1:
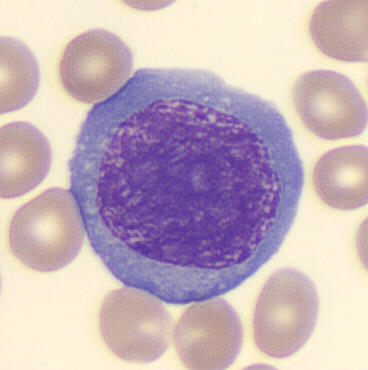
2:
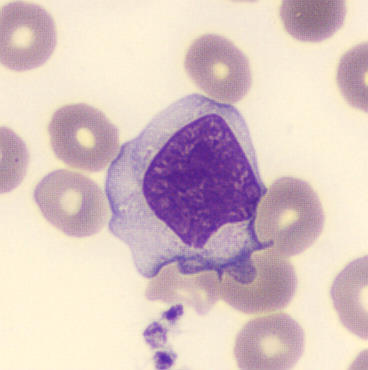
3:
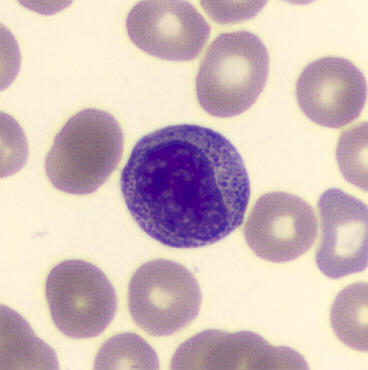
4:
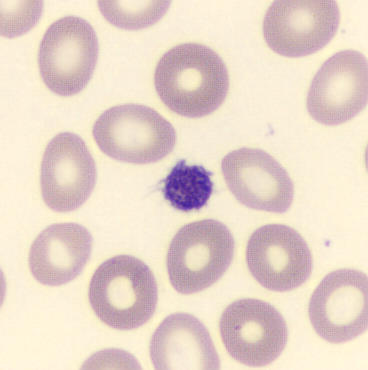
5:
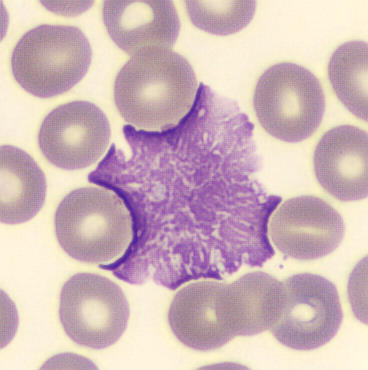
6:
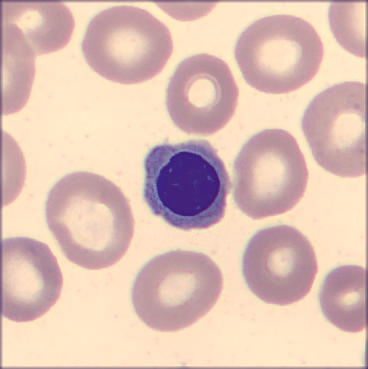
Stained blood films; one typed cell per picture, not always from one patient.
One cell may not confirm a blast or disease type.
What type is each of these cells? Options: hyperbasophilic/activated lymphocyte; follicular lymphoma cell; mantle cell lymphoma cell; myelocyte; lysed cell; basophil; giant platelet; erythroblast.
1: hyperbasophilic/activated lymphocyte
2: hyperbasophilic/activated lymphocyte
3: myelocyte
4: giant platelet
5: lysed cell
6: erythroblast